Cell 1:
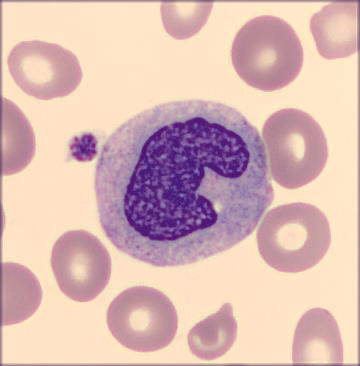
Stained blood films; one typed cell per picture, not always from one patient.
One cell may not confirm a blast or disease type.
Monocyte.
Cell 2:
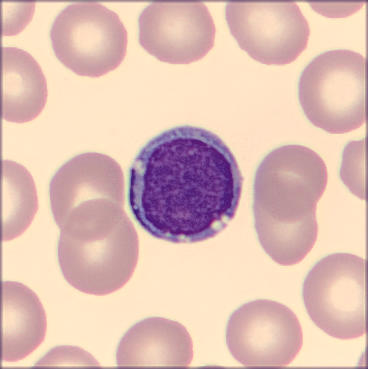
Lymphocyte.
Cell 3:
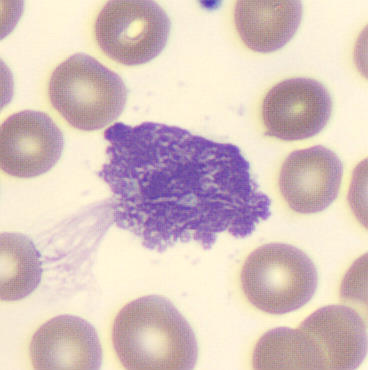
Lysed cell.
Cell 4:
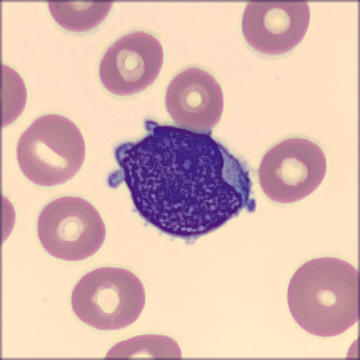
Lymphoblast.